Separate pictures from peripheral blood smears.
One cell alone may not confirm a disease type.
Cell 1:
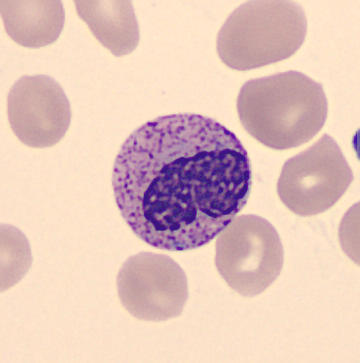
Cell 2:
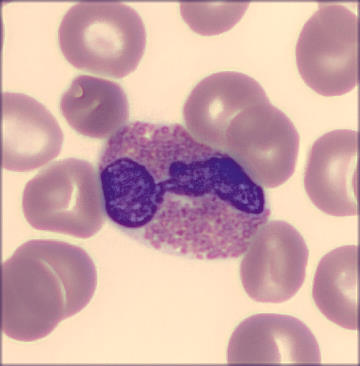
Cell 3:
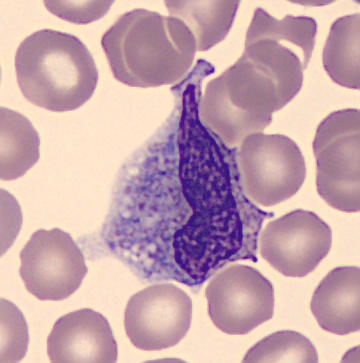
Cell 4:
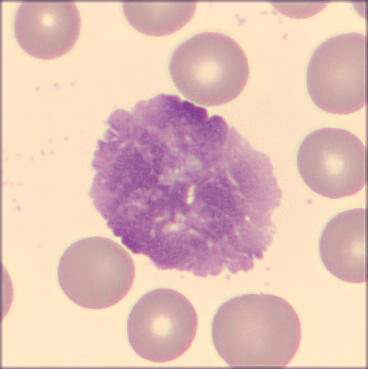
Cell 1: metamyelocyte
Cell 2: eosinophil
Cell 3: metamyelocyte
Cell 4: lysed cell